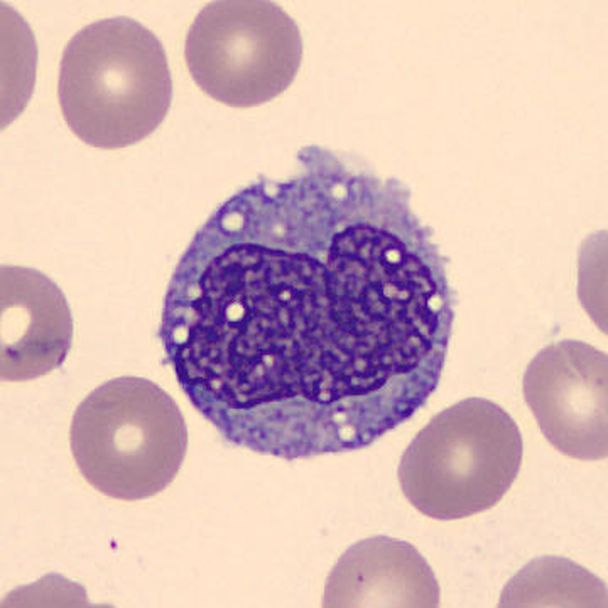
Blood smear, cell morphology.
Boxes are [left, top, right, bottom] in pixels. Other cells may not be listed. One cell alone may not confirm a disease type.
Monoblast: [157, 142, 458, 466]